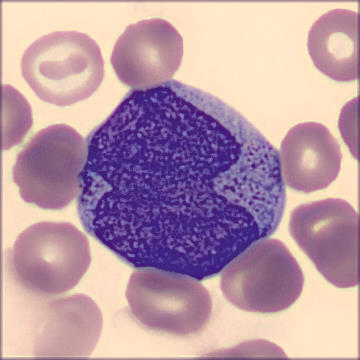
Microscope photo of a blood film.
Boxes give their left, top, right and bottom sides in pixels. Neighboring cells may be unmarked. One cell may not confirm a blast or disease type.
left=78, top=78, right=282, bottom=280: acute promyelocytic leukemia (AML-M3) cell